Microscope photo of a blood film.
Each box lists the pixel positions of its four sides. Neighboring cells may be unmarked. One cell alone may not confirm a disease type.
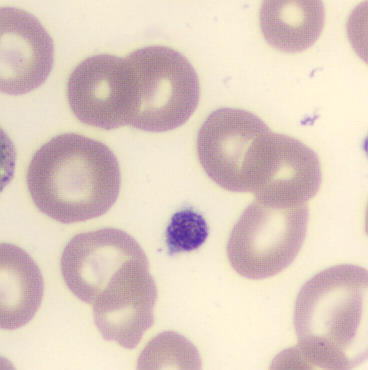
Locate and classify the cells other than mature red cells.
Giant platelet: left=149, top=198, right=222, bottom=265